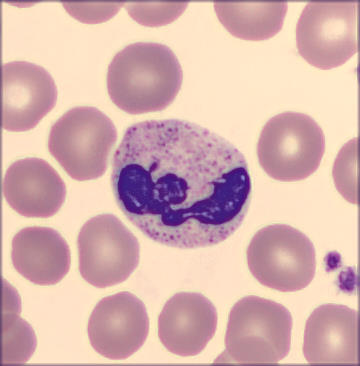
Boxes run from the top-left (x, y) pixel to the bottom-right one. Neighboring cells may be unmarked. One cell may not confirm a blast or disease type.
Peripheral blood smear.
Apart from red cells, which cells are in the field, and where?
Neutrophil: (110, 116) to (253, 251)